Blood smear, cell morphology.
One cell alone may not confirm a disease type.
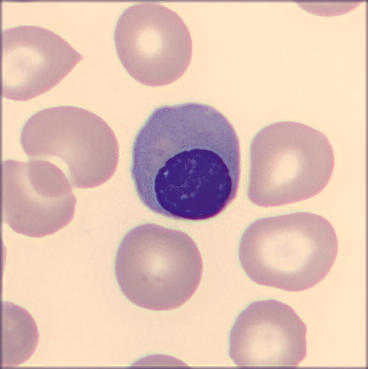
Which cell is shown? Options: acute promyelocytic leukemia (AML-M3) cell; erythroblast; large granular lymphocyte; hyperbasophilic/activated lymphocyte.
Erythroblast.